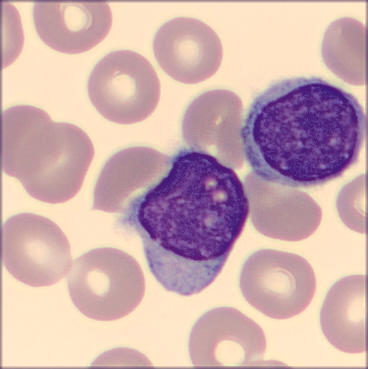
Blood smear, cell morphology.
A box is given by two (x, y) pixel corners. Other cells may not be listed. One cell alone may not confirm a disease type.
(128, 148)-(249, 297): chronic lymphocytic leukemia cell
(240, 75)-(362, 187): chronic lymphocytic leukemia cell